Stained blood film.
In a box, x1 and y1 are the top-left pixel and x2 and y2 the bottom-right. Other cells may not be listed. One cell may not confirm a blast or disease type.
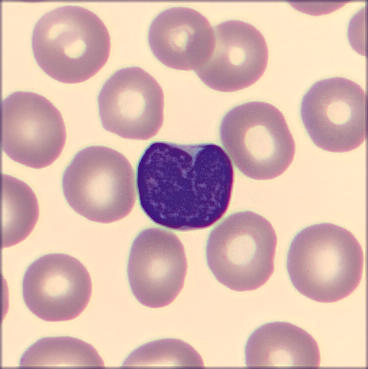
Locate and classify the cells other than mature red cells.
Follicular lymphoma cell: x1=134 y1=139 x2=233 y2=230